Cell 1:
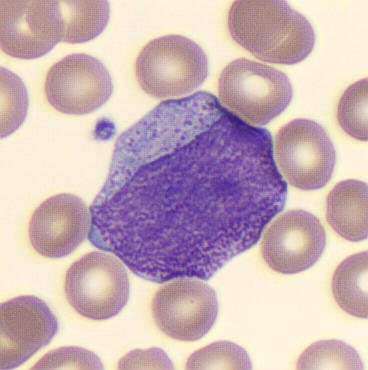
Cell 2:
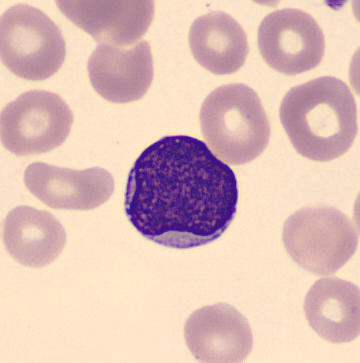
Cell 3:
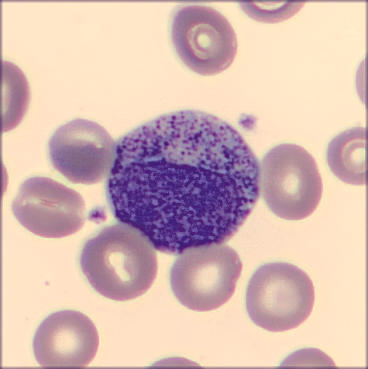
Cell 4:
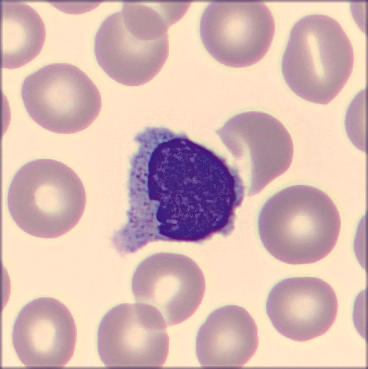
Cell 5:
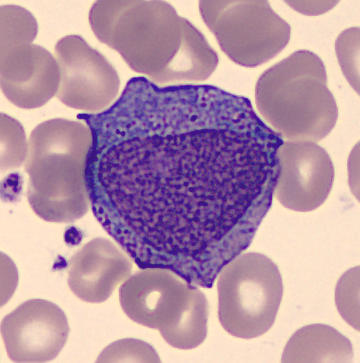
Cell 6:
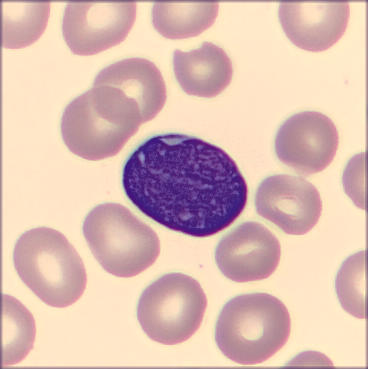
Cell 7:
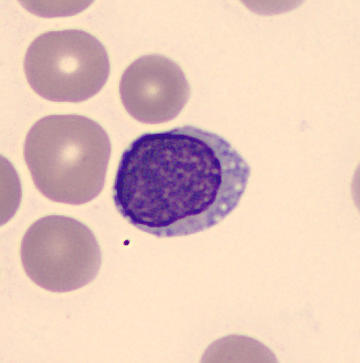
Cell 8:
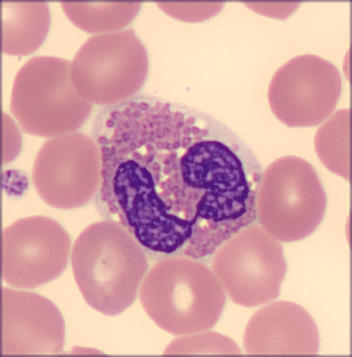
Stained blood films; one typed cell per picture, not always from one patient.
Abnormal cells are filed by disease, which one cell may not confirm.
Cell 1: myeloblast
Cell 2: lymphoblast
Cell 3: myelocyte
Cell 4: large granular lymphocyte
Cell 5: promyelocyte
Cell 6: lymphoblast
Cell 7: chronic lymphocytic leukemia cell
Cell 8: eosinophil